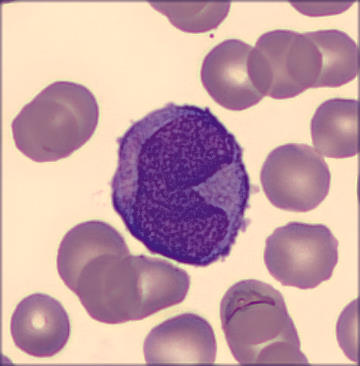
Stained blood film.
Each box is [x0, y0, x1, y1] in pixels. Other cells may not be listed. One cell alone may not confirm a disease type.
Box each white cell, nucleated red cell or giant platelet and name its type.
Acute promyelocytic leukemia (AML-M3) cell: [109, 102, 252, 267]